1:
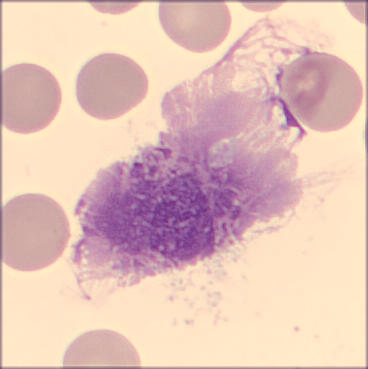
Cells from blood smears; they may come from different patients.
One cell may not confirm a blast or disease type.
Lysed cell.
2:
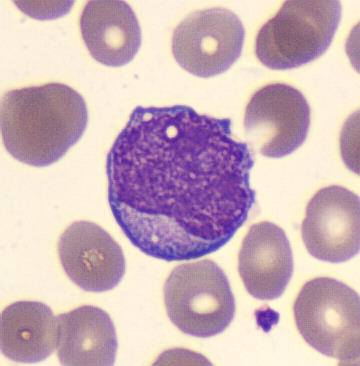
Mantle cell lymphoma cell.
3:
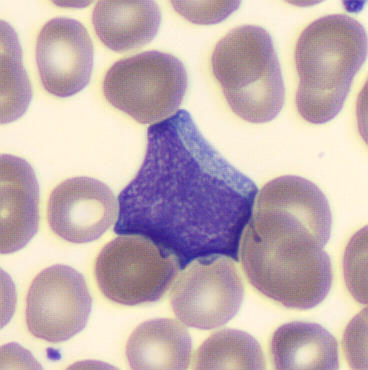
Undifferentiated blast.
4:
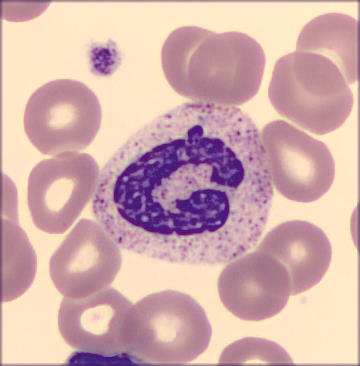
Neutrophil.